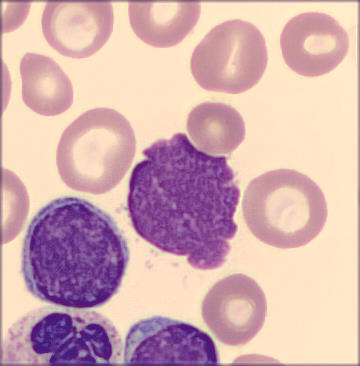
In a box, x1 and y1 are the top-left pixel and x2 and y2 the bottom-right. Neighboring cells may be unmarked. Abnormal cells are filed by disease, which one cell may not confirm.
Microscope photo of a blood film.
3 cells are marked: chronic lymphocytic leukemia cell (2) and lysed cell (1).
Chronic lymphocytic leukemia cell: x1=18 y1=194 x2=130 y2=309
Chronic lymphocytic leukemia cell: x1=121 y1=314 x2=219 y2=365
Lysed cell: x1=126 y1=118 x2=240 y2=265